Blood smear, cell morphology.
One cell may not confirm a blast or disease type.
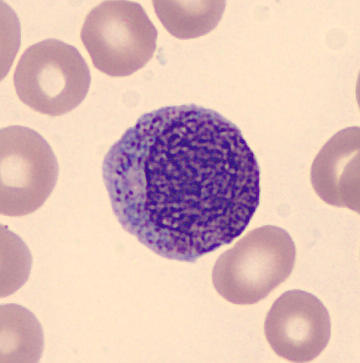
Promyelocyte.